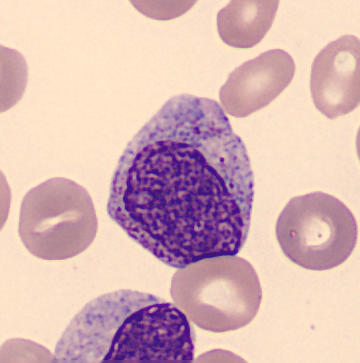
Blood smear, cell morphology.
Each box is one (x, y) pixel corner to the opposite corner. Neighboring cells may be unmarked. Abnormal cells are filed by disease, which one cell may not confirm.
Myelocyte: (106, 95) to (255, 270)